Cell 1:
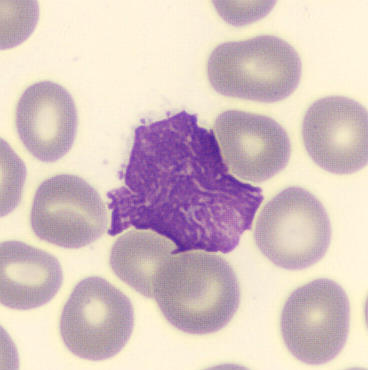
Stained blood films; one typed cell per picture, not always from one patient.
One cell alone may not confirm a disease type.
Lysed cell.
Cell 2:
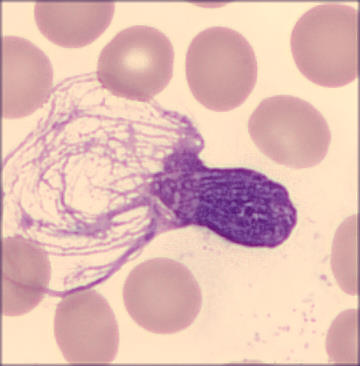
Lysed cell.
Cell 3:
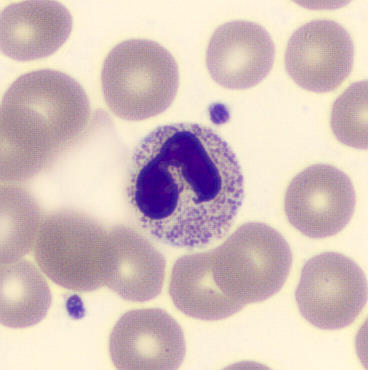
Neutrophil.
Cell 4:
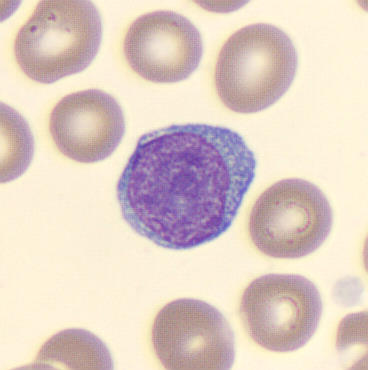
Chronic lymphocytic leukemia cell.
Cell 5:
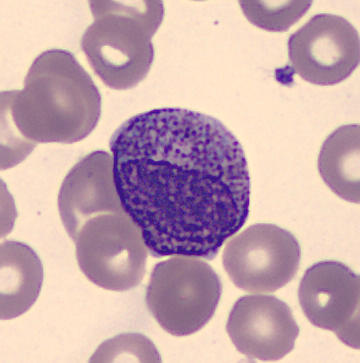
Promyelocyte.
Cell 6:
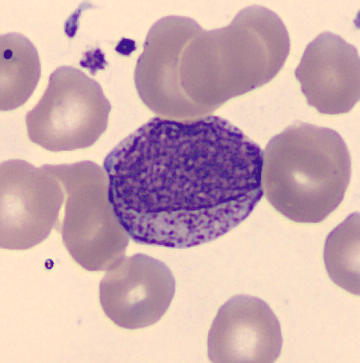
Myelocyte.